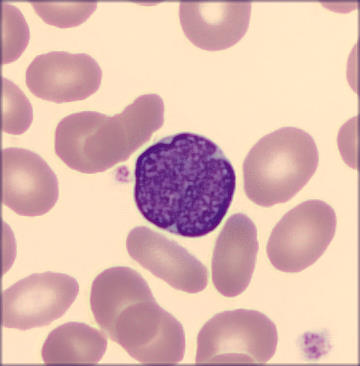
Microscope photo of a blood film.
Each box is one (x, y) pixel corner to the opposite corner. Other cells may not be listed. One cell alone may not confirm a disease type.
Lymphoblast: (130, 129) to (236, 238)